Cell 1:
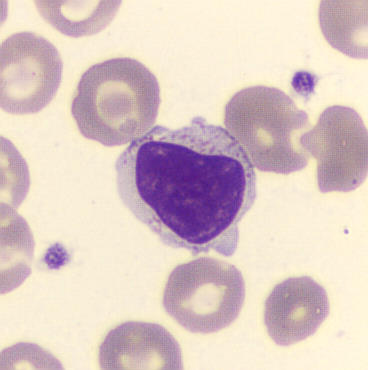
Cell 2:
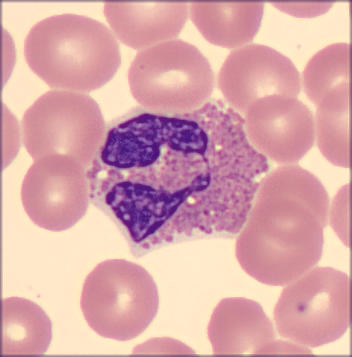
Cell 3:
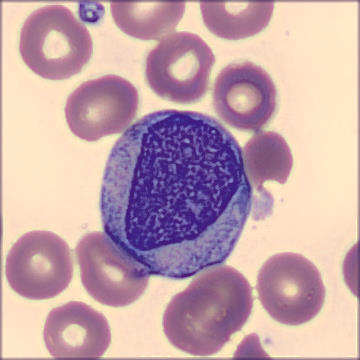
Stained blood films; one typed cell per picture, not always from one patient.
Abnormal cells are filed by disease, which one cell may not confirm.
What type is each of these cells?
Cell 1: large granular lymphocyte
Cell 2: eosinophil
Cell 3: acute promyelocytic leukemia (AML-M3) cell